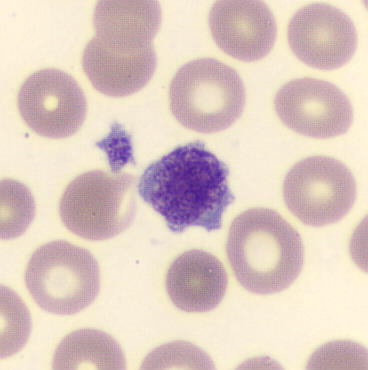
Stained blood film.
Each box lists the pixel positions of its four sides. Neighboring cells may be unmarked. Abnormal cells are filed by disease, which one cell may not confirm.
Giant platelet: left=137, top=140, right=236, bottom=234